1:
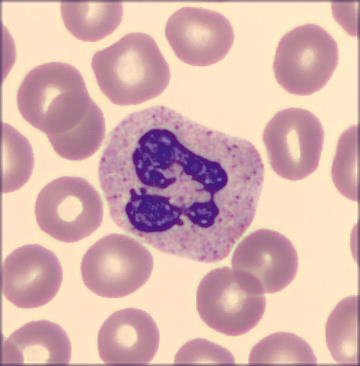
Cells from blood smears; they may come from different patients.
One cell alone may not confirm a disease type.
Neutrophil.
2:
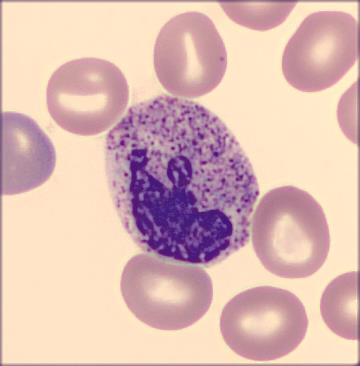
Neutrophil.